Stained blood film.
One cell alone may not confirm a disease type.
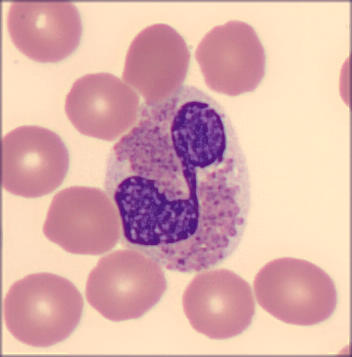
Eosinophil.